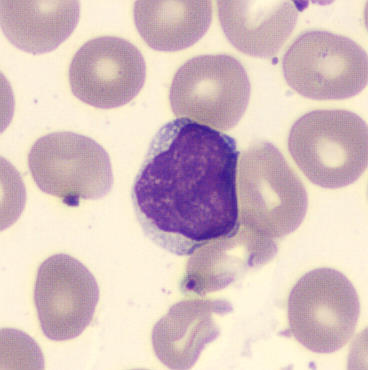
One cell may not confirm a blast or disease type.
Microscope photo of a blood film.
Chronic lymphocytic leukemia cell.